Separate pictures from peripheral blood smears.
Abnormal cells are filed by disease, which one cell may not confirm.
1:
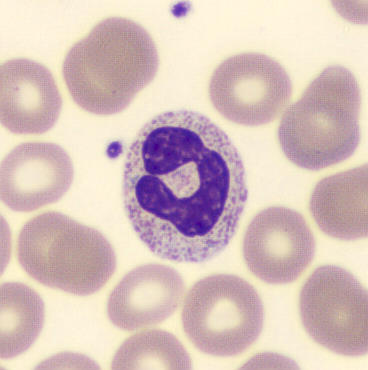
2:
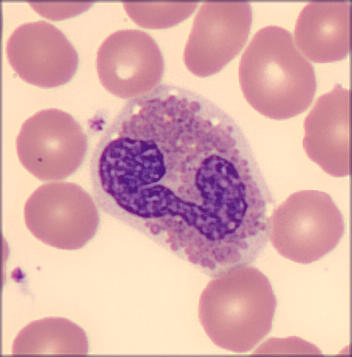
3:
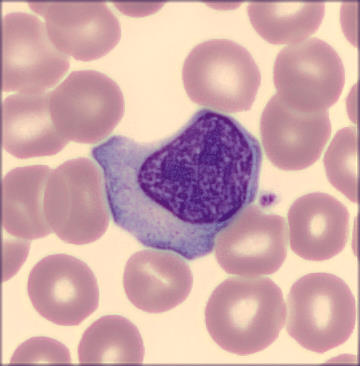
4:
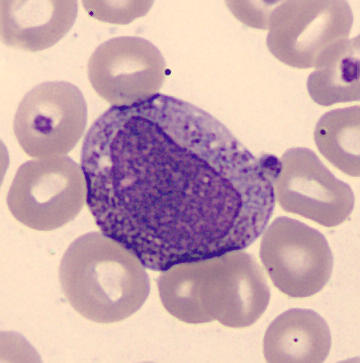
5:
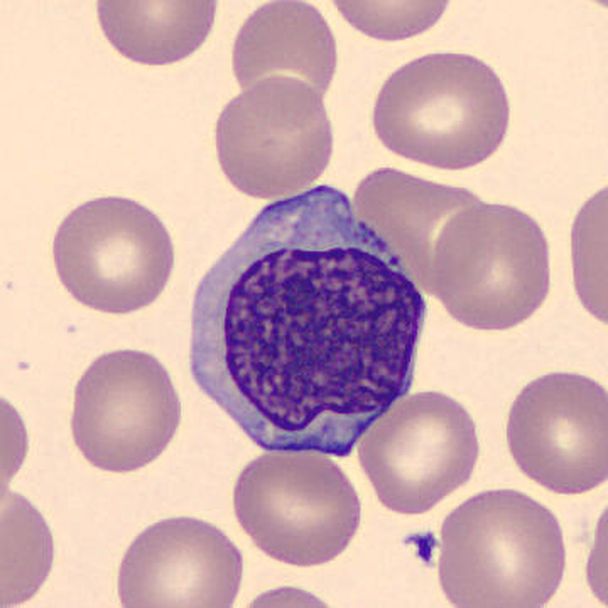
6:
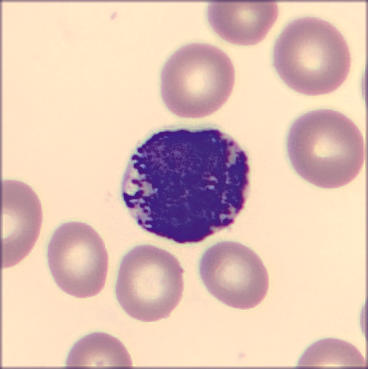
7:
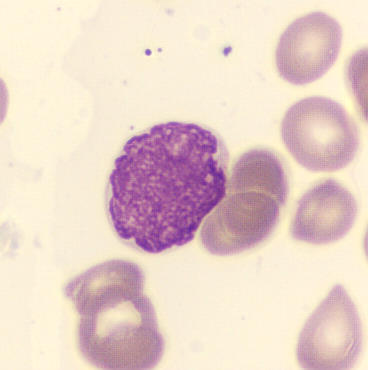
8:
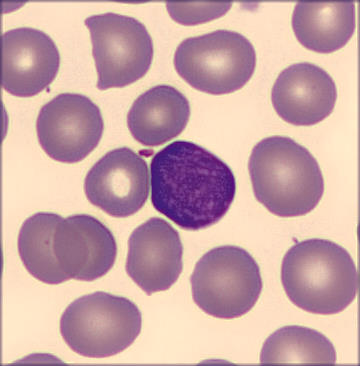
1: neutrophil
2: eosinophil
3: hyperbasophilic/activated lymphocyte
4: promyelocyte
5: marginal zone lymphoma cell
6: basophil
7: lymphoblast
8: follicular lymphoma cell